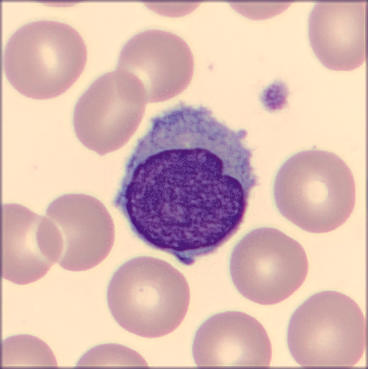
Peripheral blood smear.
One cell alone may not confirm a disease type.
Marginal zone lymphoma cell.